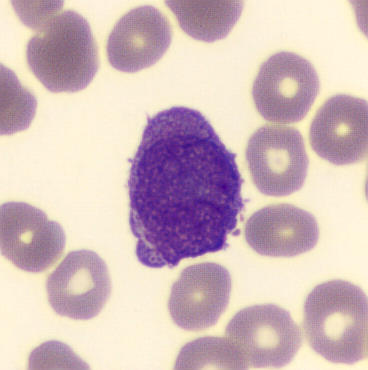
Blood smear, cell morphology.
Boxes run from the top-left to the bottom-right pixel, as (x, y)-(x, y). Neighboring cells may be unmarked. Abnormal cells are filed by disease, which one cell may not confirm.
Acute promyelocytic leukemia (AML-M3) cell: (124, 106)-(245, 268)